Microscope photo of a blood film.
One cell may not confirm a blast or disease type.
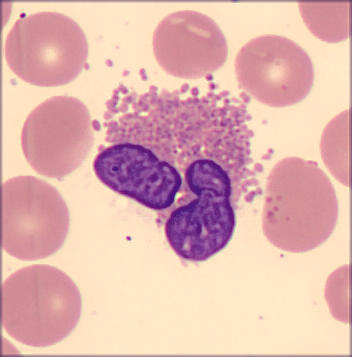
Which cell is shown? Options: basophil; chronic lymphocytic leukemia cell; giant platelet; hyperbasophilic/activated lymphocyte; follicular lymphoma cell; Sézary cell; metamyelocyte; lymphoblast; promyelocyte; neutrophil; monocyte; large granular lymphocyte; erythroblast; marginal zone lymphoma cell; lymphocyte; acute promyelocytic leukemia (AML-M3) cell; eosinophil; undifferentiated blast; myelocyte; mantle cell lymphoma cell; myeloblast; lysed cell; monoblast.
The cell is an eosinophil.